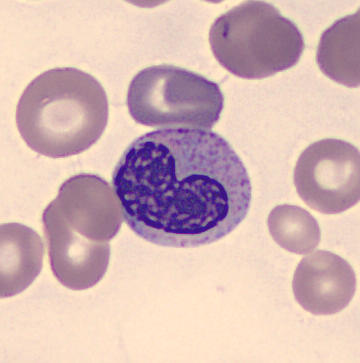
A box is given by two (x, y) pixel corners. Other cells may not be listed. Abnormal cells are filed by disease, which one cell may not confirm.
Blood smear, cell morphology.
(110, 123)-(254, 252): metamyelocyte